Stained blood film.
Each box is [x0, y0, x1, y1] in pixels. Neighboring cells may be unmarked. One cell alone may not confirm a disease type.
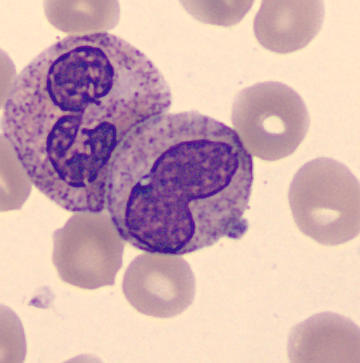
Metamyelocyte: [107, 110, 255, 256]